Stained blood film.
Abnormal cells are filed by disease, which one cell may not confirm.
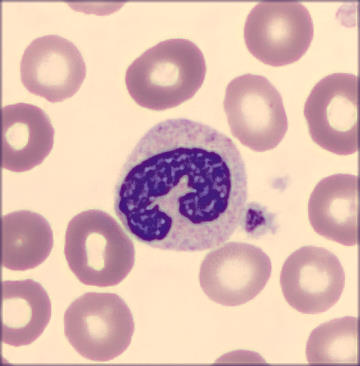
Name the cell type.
Neutrophil.